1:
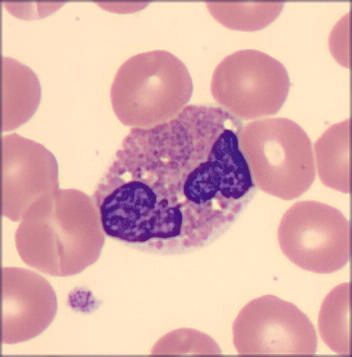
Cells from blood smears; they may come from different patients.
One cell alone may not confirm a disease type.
Eosinophil.
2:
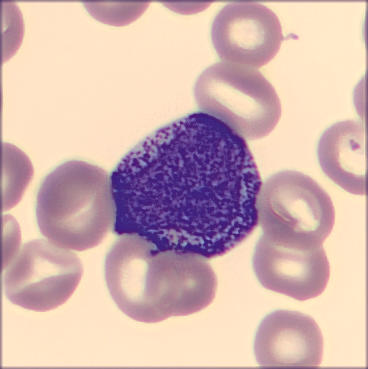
Myelocyte.
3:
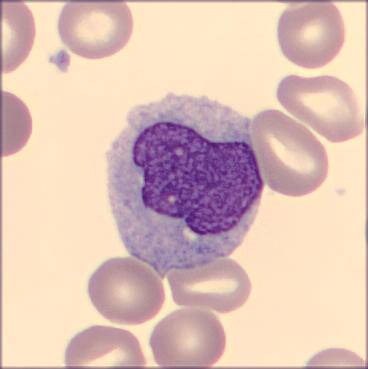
Monocyte.
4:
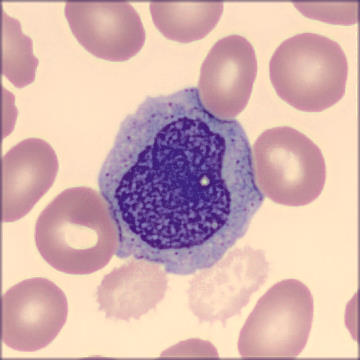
Monocyte.
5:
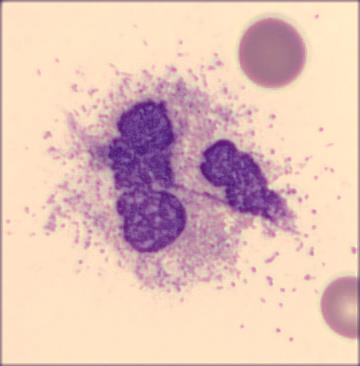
Lysed cell.
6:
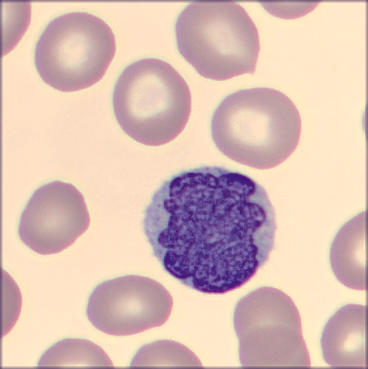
Monocyte.